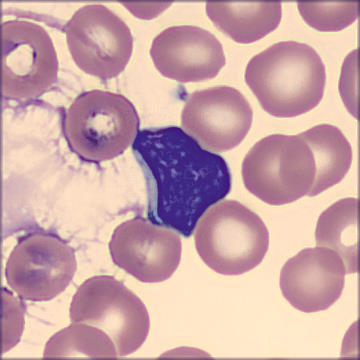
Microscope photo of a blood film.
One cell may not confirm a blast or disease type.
Cell type: chronic lymphocytic leukemia cell.